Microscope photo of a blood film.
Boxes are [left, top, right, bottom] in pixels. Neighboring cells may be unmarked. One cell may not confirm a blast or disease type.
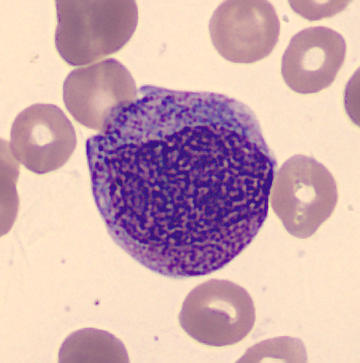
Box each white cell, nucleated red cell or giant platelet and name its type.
Monocyte: [85, 81, 277, 280]